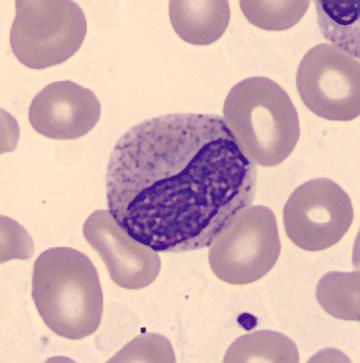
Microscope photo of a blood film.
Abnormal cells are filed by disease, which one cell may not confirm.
Classified as a metamyelocyte.